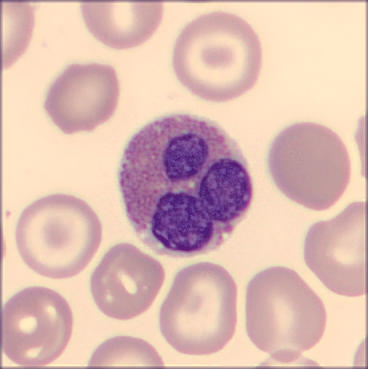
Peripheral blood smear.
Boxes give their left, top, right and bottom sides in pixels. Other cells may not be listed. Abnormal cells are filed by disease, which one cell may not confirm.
Eosinophil: left=115, top=112, right=254, bottom=260